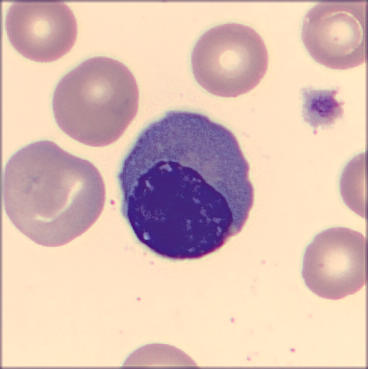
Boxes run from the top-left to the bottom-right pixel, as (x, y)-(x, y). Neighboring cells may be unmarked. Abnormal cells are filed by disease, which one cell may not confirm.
Microscope photo of a blood film.
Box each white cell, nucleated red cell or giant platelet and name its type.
Erythroblast: (116, 106)-(255, 260)